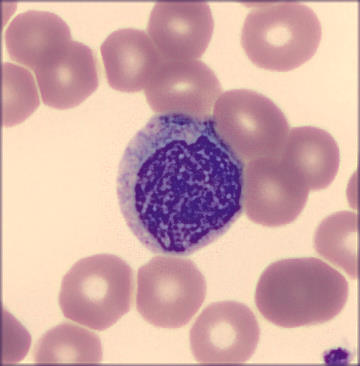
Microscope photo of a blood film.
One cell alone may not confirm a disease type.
Myelocyte.